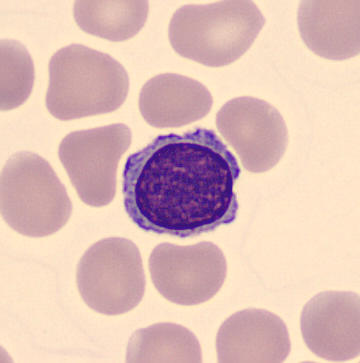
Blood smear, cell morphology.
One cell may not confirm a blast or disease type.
The cell is a marginal zone lymphoma cell.